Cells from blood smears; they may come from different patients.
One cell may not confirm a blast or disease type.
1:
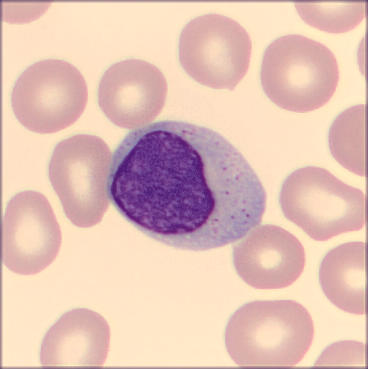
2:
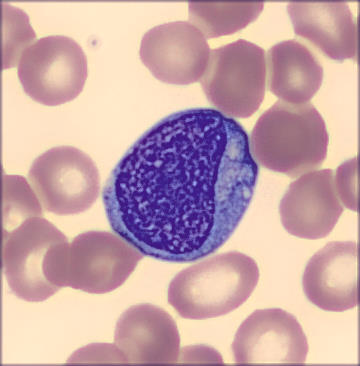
1: large granular lymphocyte
2: myeloblast